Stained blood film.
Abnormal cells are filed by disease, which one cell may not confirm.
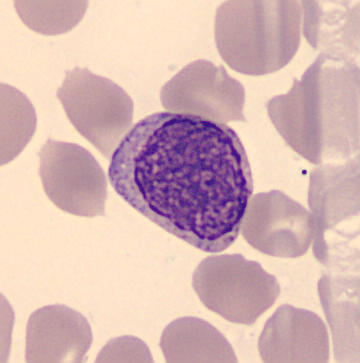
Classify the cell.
The cell is a myelocyte.